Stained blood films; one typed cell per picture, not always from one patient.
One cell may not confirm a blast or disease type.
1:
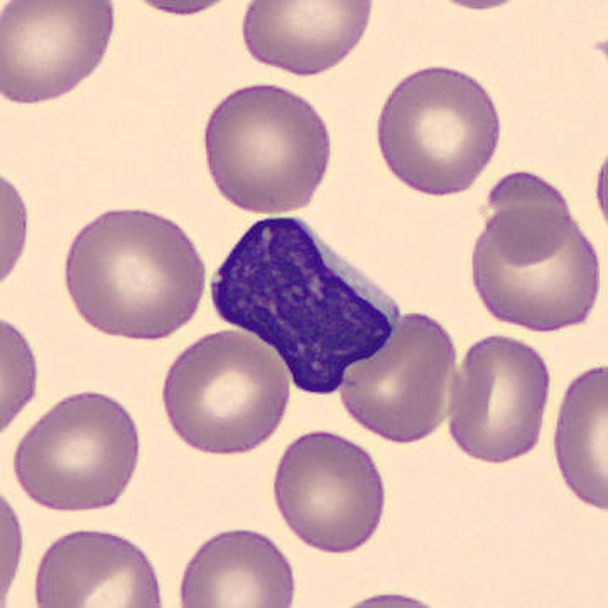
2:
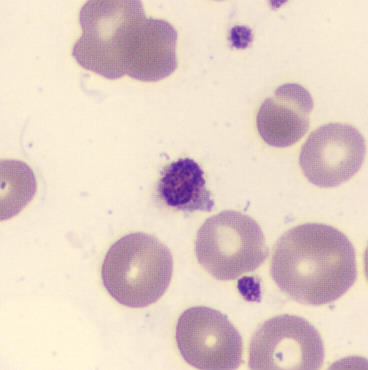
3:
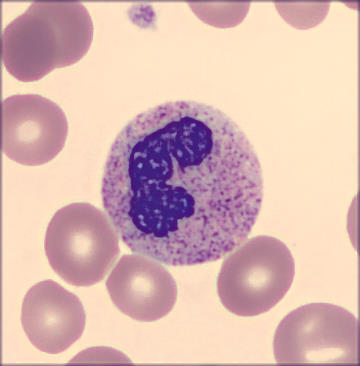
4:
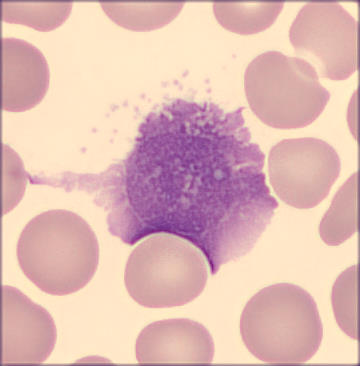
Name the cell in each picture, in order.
1: chronic lymphocytic leukemia cell
2: giant platelet
3: neutrophil
4: lysed cell